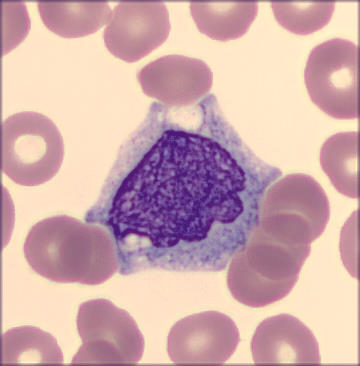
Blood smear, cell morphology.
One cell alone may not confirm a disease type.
Classified as a monocyte.